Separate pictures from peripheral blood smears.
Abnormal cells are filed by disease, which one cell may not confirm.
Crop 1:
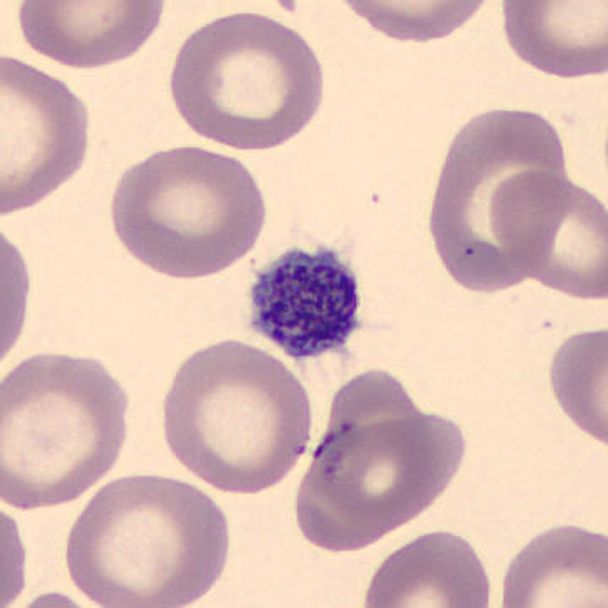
Giant platelet.
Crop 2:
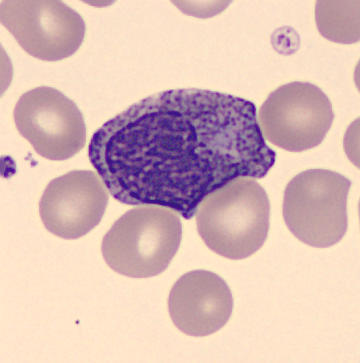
Myelocyte.
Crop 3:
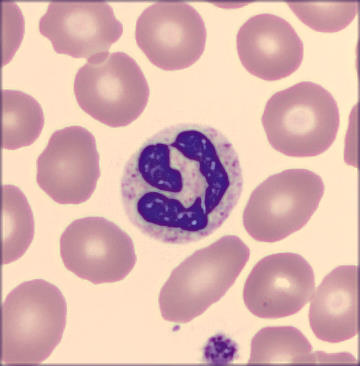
Neutrophil.
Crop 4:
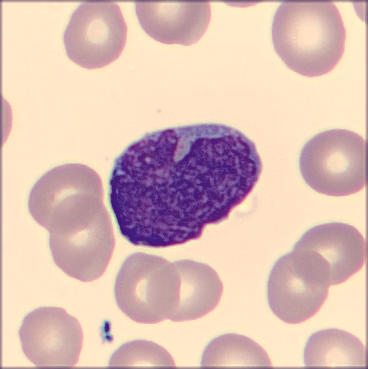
Lymphoblast.